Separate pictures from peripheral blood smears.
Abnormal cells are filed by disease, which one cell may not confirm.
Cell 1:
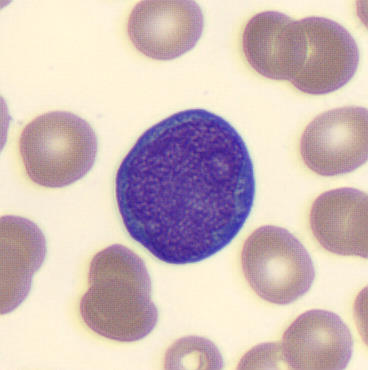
Myeloblast.
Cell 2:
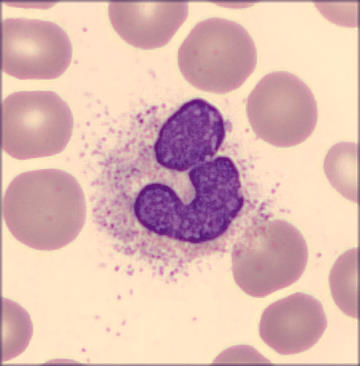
Lysed cell.
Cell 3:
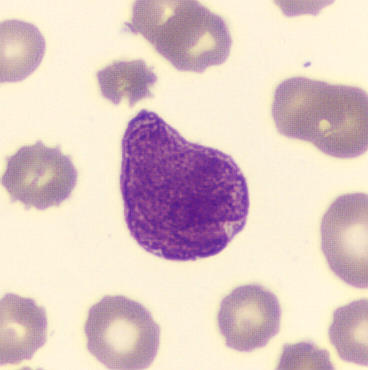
Acute promyelocytic leukemia (AML-M3) cell.
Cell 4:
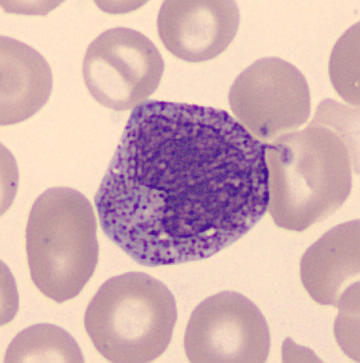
Myelocyte.
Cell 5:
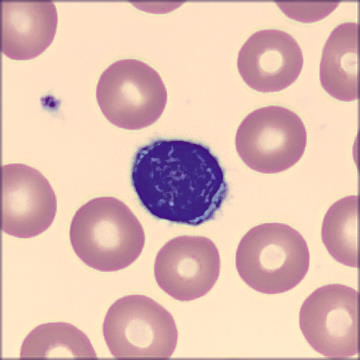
Chronic lymphocytic leukemia cell.
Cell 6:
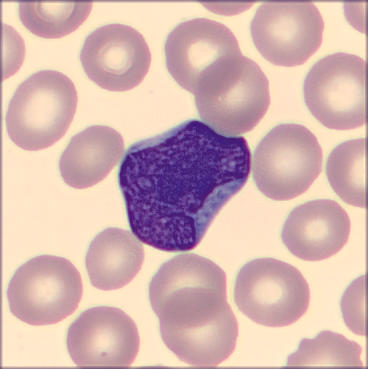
Lymphoblast.